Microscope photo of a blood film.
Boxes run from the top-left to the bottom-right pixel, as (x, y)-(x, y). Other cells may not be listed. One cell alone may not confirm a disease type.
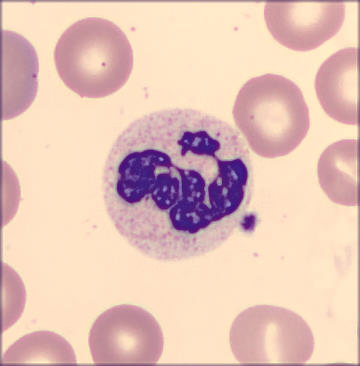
Neutrophil: (101, 106)-(251, 263)